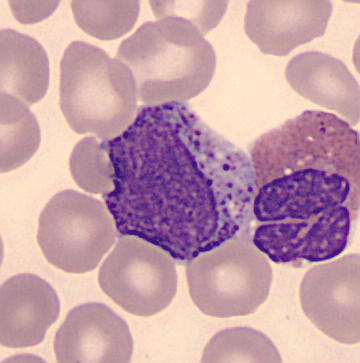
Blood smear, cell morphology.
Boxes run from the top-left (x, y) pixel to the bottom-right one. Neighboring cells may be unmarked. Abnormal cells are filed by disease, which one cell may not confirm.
(96, 99) to (251, 264): large granular lymphocyte